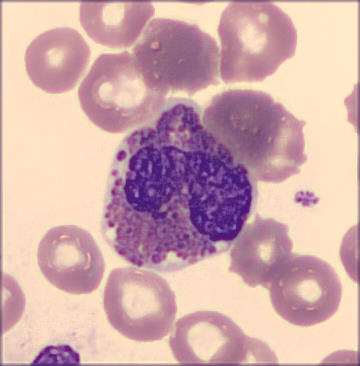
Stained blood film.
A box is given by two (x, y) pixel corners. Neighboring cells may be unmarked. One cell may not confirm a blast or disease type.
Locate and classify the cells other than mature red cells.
Eosinophil: (20, 343)-(86, 366)
Eosinophil: (98, 101)-(255, 273)